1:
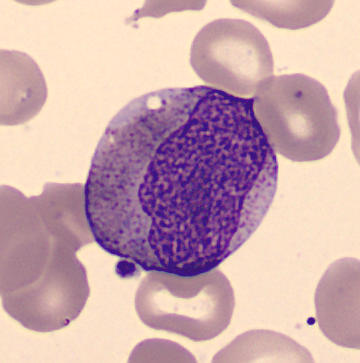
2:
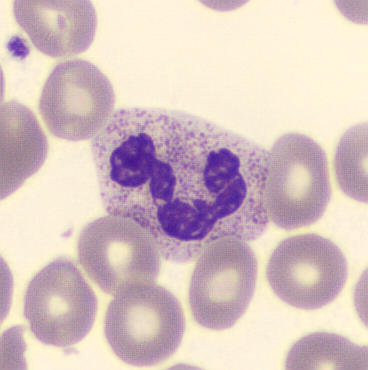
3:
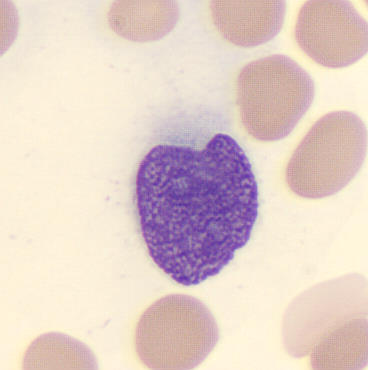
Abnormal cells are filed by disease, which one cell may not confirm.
Cells from blood smears; they may come from different patients.
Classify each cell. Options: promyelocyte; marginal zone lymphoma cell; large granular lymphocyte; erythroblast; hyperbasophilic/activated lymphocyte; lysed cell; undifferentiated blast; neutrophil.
1: promyelocyte
2: neutrophil
3: lysed cell